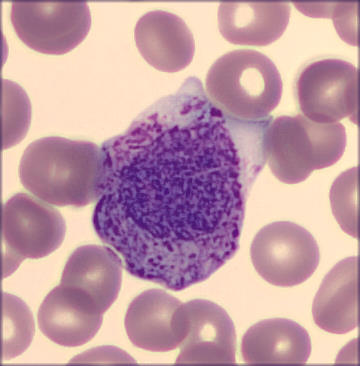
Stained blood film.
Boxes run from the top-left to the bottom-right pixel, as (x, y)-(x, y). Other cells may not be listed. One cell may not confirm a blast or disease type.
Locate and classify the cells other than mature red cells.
Acute promyelocytic leukemia (AML-M3) cell: (89, 79)-(259, 293)